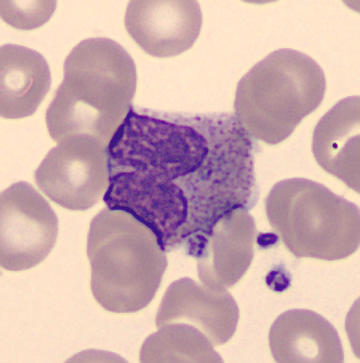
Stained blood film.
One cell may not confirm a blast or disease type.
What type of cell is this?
This is a metamyelocyte.